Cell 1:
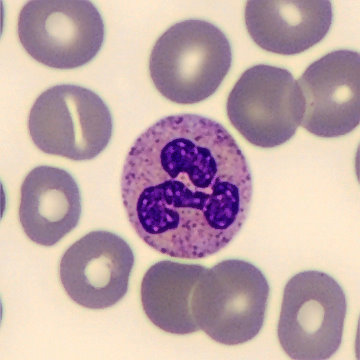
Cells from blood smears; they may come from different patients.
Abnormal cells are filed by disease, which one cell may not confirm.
Neutrophil.
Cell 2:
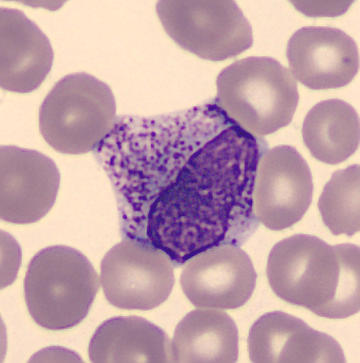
Myelocyte.